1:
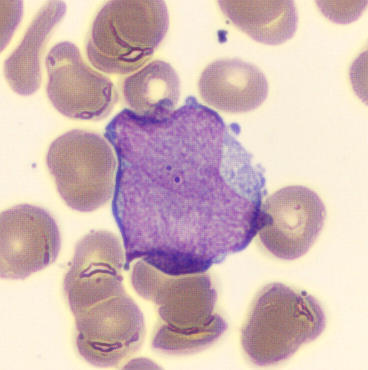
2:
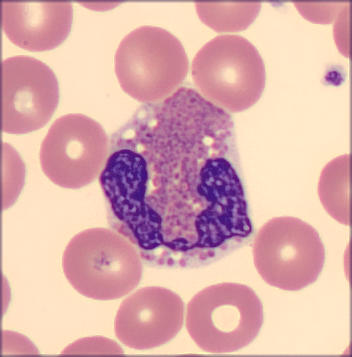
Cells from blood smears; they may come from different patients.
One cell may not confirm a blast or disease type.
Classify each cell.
1: acute promyelocytic leukemia (AML-M3) cell
2: eosinophil